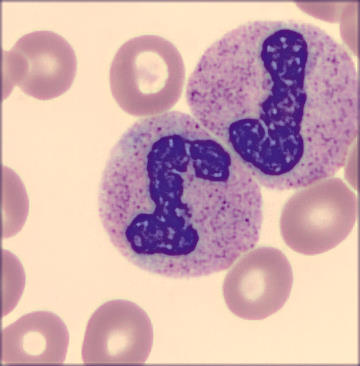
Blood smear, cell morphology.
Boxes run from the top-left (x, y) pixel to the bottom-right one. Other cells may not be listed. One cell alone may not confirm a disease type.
(95, 109) to (263, 279): neutrophil
(186, 17) to (356, 193): neutrophil